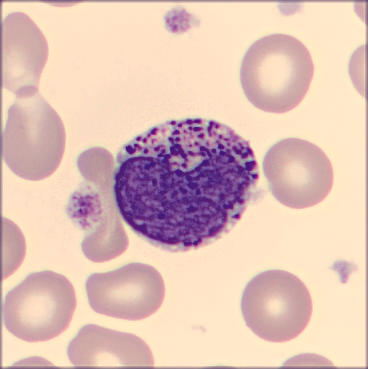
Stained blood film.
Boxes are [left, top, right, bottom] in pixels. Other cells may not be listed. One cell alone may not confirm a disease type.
[111, 115, 260, 255]: basophil